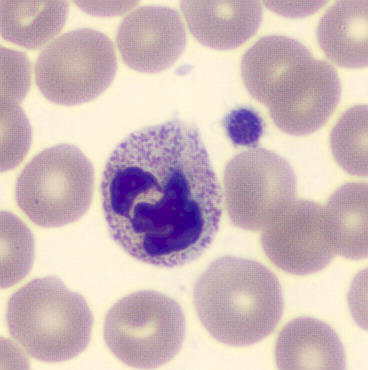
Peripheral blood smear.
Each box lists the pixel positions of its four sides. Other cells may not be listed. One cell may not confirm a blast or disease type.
Neutrophil: left=98, top=119, right=223, bottom=270